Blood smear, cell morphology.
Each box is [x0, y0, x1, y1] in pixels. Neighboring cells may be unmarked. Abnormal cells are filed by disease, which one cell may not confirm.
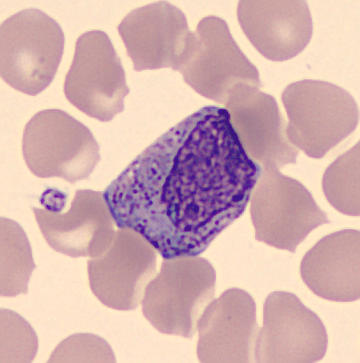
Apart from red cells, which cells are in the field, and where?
Myelocyte: [104, 105, 260, 260]